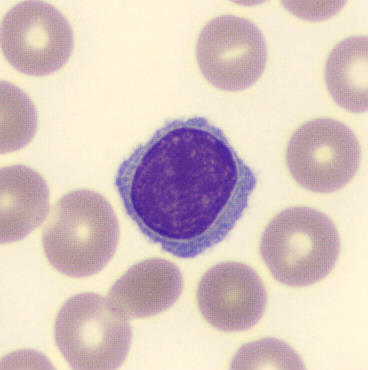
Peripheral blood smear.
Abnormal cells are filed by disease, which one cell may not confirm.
Marginal zone lymphoma cell.